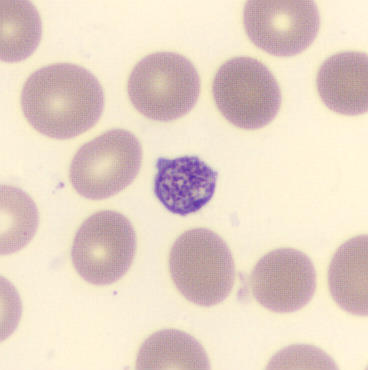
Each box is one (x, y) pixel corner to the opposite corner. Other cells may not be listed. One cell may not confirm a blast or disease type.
Stained blood film.
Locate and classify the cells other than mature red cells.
Giant platelet: (151, 153) to (220, 218)